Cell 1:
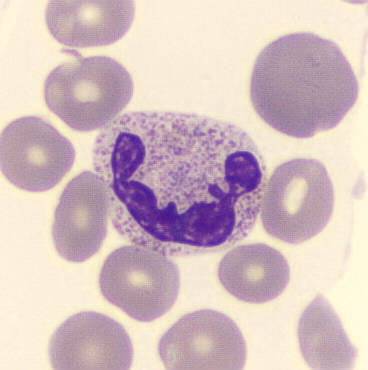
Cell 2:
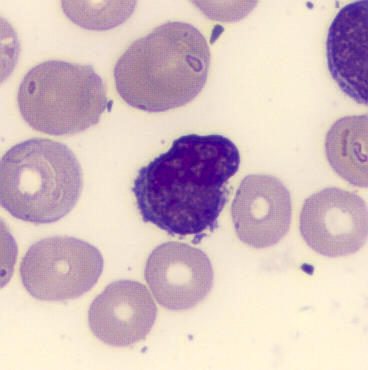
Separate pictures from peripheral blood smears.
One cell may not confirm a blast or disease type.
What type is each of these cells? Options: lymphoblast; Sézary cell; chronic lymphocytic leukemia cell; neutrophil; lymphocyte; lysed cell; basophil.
Cell 1: neutrophil
Cell 2: lymphoblast